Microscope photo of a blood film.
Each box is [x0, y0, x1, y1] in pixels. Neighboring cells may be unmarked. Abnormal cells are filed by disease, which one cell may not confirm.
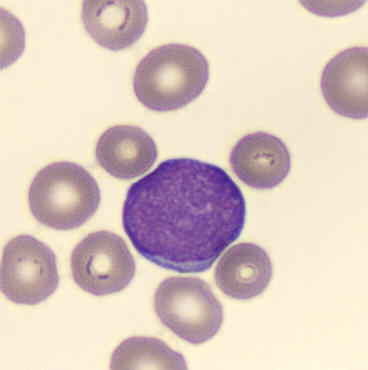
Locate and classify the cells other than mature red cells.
Undifferentiated blast: [121, 154, 248, 274]